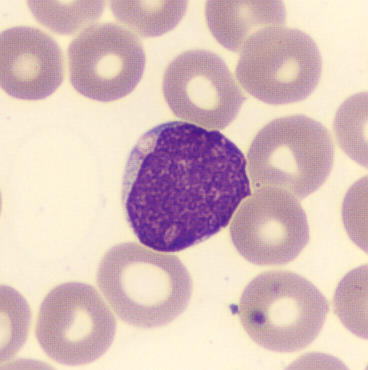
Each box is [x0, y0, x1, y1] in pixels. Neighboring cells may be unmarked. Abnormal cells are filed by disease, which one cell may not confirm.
Peripheral blood smear.
Undifferentiated blast: [118, 117, 248, 252]